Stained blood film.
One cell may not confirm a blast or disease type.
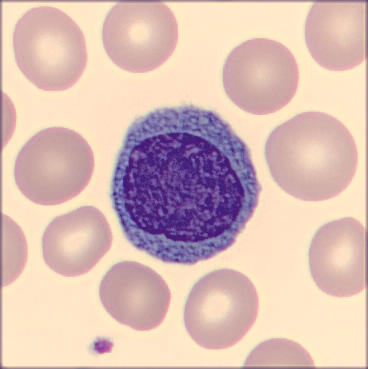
Hyperbasophilic/activated lymphocyte.